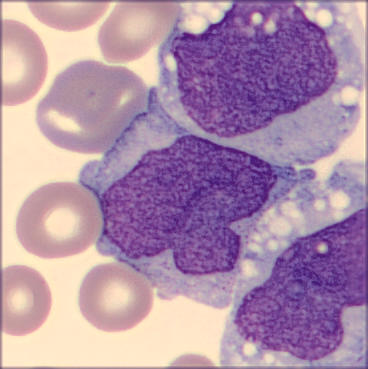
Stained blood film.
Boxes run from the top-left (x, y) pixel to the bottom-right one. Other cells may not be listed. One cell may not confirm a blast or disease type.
Monoblast: (89, 109) to (368, 369)